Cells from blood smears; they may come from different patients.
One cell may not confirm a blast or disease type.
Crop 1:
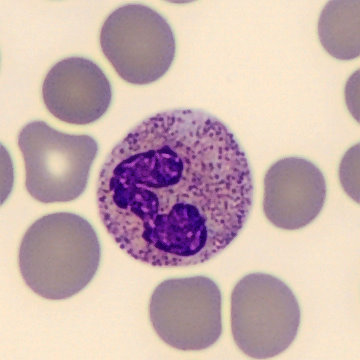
Neutrophil.
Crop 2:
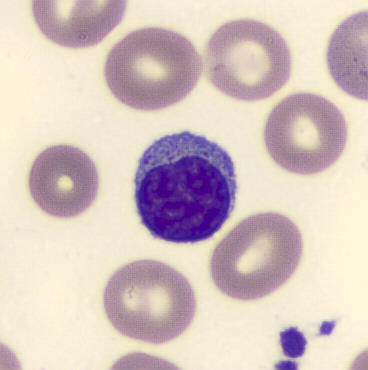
Lymphocyte.